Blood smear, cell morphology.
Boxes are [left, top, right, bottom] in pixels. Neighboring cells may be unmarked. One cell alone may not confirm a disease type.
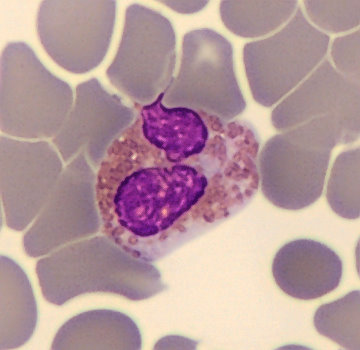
[94, 92, 261, 264]: eosinophil